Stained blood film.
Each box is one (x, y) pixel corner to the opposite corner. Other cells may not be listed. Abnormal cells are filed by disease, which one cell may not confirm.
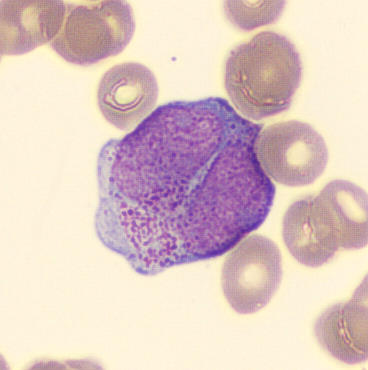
Acute promyelocytic leukemia (AML-M3) cell: (90, 93) to (278, 279)